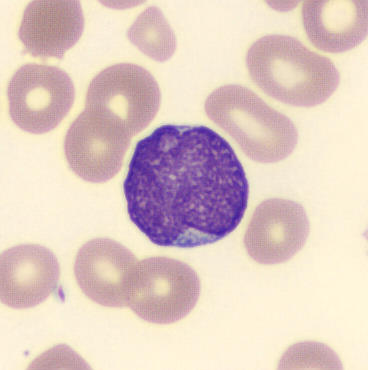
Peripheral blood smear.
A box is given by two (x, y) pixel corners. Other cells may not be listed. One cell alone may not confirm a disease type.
Mantle cell lymphoma cell: (122, 121)-(252, 252)